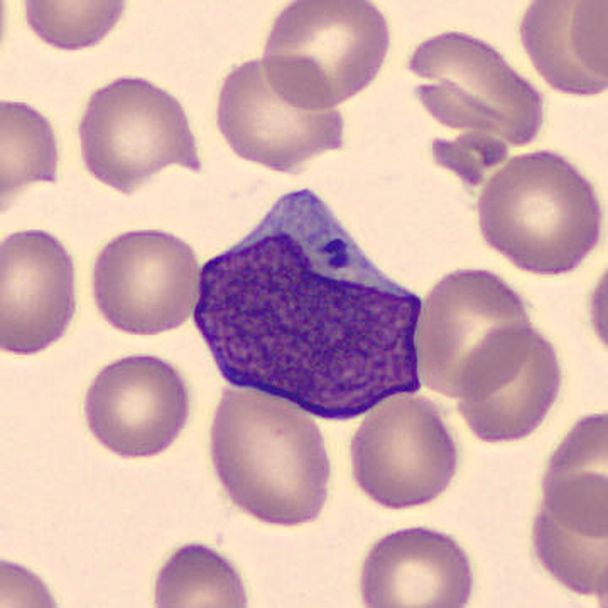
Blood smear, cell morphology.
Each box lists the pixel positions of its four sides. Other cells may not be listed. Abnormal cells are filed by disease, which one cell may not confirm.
left=190, top=190, right=426, bottom=426: myeloblast